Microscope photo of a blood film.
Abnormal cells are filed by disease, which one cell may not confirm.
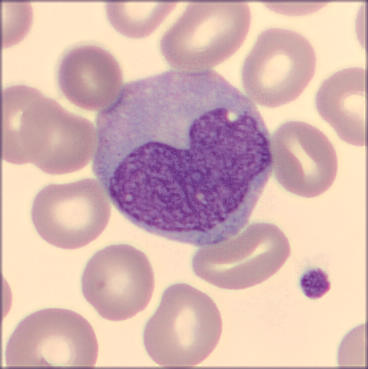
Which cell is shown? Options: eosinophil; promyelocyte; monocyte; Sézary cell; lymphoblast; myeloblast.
Monocyte.